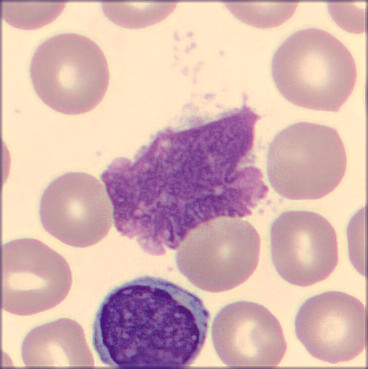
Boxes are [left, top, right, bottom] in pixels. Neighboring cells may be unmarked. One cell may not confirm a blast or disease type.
Peripheral blood smear.
Marginal zone lymphoma cell: [74, 283, 214, 365]
Lysed cell: [100, 101, 265, 257]